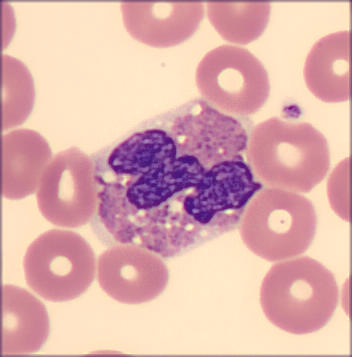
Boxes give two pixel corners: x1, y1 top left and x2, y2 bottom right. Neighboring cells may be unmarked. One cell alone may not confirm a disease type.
Microscope photo of a blood film.
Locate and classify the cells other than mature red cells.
Eosinophil: x1=91 y1=98 x2=262 y2=260